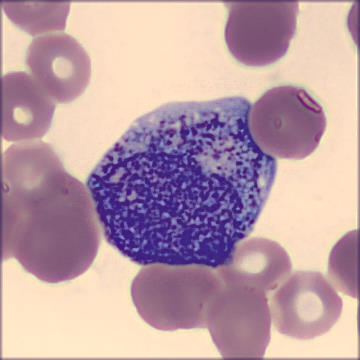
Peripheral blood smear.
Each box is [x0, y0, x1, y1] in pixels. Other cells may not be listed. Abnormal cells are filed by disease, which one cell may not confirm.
Promyelocyte: [85, 96, 280, 269]